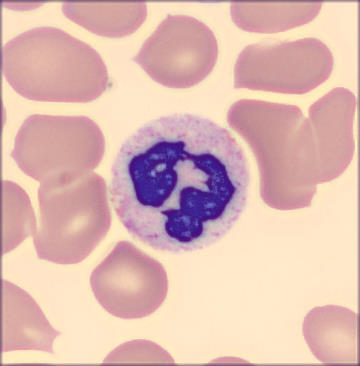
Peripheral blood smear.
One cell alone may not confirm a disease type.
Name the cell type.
This is a neutrophil.